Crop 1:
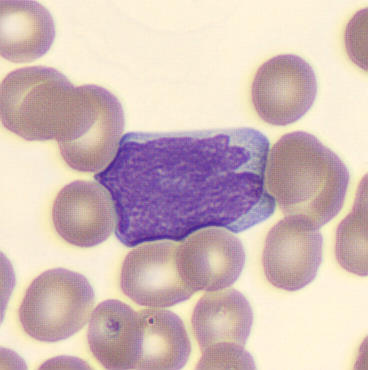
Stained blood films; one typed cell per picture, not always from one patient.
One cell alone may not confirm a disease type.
Lymphoblast.
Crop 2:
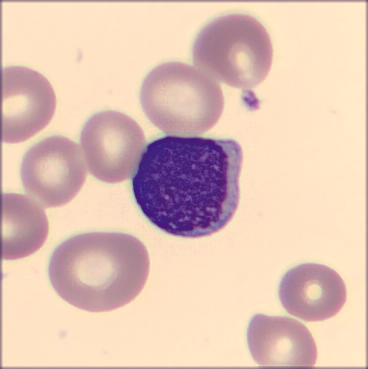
Lymphoblast.
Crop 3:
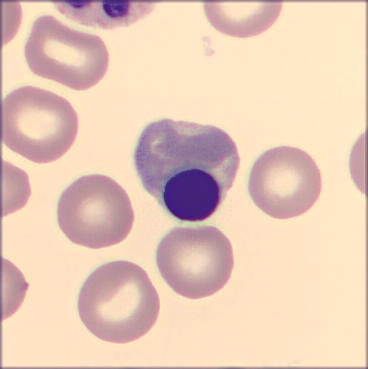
Erythroblast.
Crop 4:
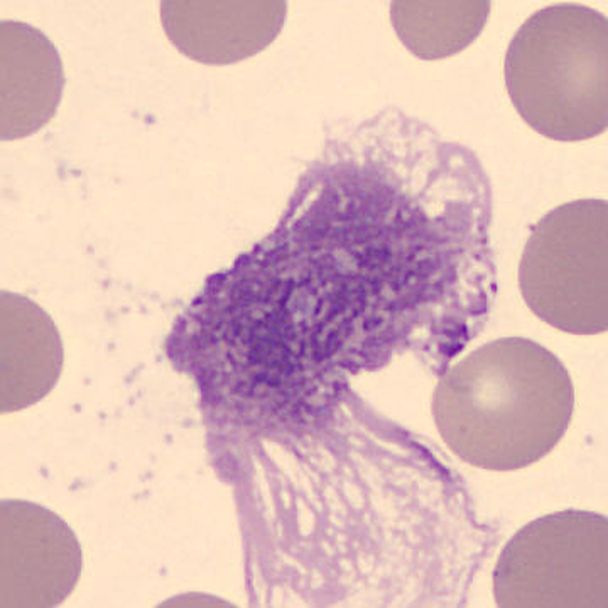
Lysed cell.
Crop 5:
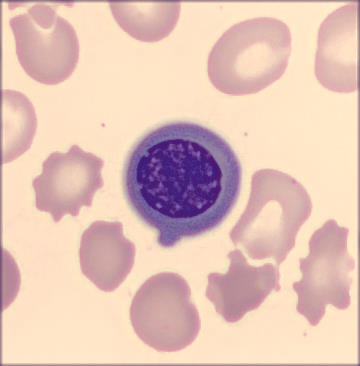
Erythroblast.
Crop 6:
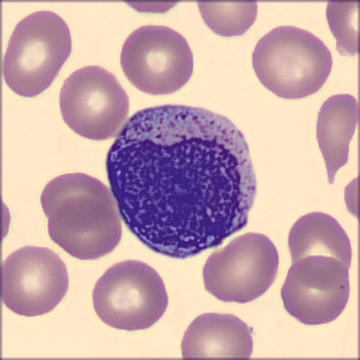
Acute promyelocytic leukemia (AML-M3) cell.